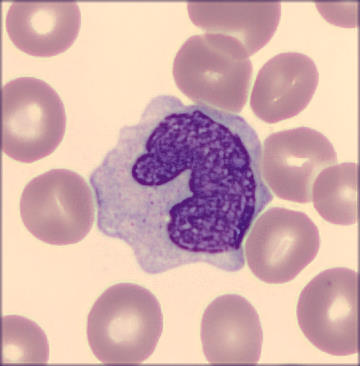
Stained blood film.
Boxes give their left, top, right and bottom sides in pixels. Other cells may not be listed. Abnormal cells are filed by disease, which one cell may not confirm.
Monocyte: left=88, top=95, right=270, bottom=275